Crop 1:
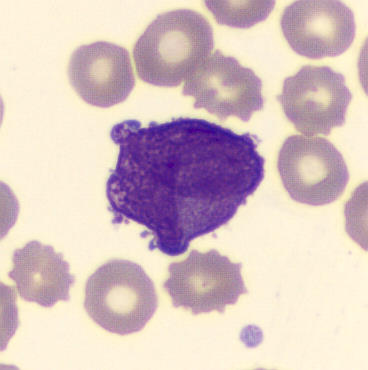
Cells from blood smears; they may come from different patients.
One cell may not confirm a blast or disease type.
Acute promyelocytic leukemia (AML-M3) cell.
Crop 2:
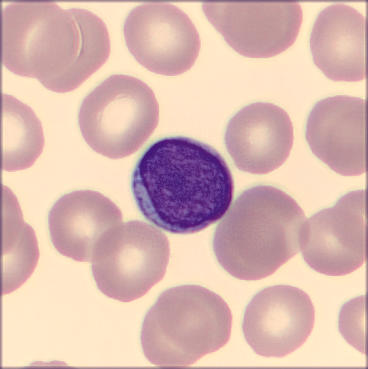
Lymphocyte.
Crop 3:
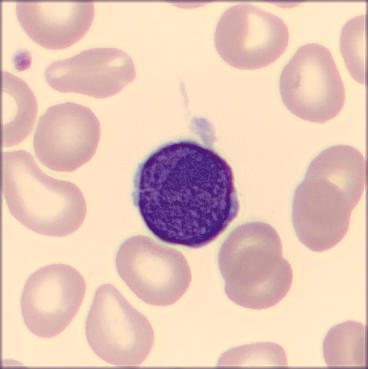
Sézary cell.
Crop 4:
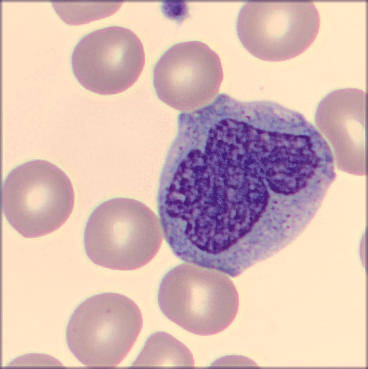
Monocyte.